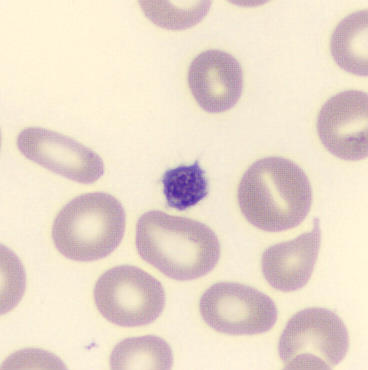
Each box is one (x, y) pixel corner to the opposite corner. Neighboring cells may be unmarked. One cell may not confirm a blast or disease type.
Microscope photo of a blood film.
(161, 147) to (205, 214): giant platelet